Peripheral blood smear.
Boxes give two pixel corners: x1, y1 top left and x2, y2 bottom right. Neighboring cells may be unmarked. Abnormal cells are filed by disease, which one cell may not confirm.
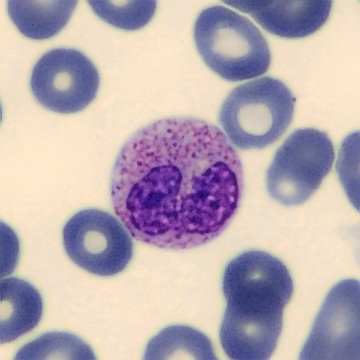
Neutrophil: x1=106 y1=115 x2=245 y2=253